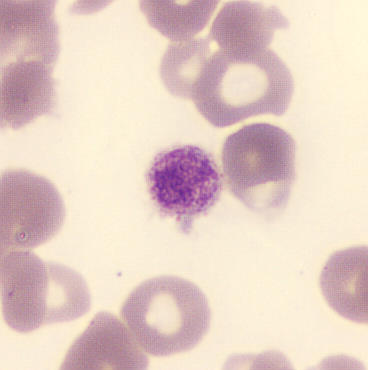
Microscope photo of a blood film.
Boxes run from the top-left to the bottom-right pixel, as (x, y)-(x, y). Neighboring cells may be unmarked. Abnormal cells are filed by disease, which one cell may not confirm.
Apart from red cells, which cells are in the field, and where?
Giant platelet: (144, 140)-(222, 232)